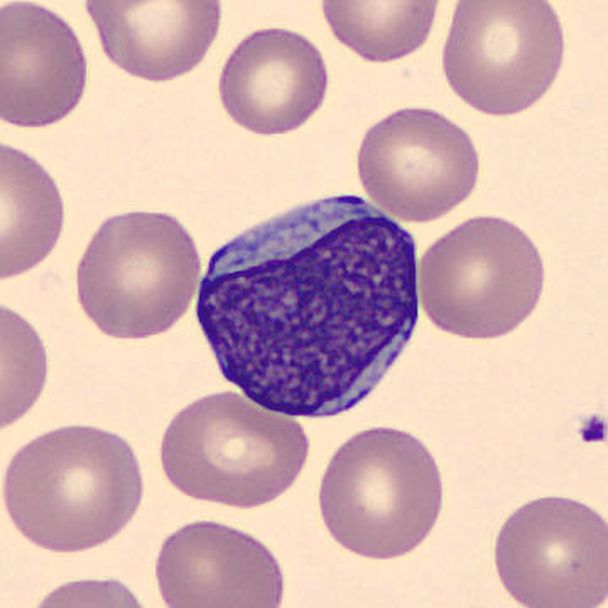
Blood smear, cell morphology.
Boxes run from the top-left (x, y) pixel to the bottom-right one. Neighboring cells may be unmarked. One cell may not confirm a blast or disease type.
Lymphocyte: (196, 192) to (424, 423)